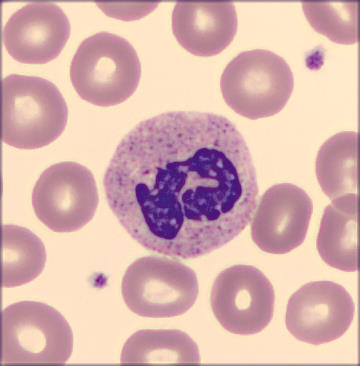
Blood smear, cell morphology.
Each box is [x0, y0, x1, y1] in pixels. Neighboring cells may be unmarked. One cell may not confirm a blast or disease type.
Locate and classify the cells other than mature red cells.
Neutrophil: [103, 109, 259, 260]